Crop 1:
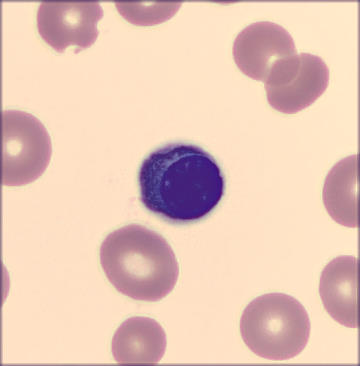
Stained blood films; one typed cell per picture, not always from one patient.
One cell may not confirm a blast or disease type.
Erythroblast.
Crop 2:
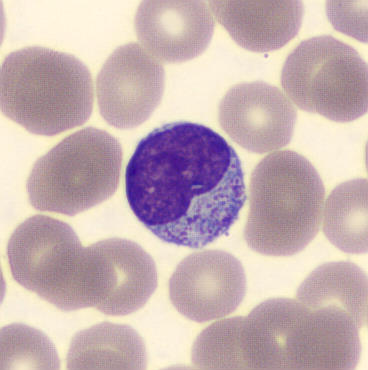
Lymphocyte.
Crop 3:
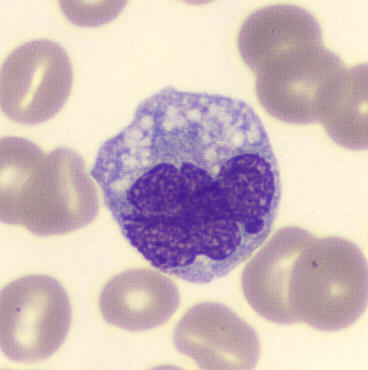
Monocyte.